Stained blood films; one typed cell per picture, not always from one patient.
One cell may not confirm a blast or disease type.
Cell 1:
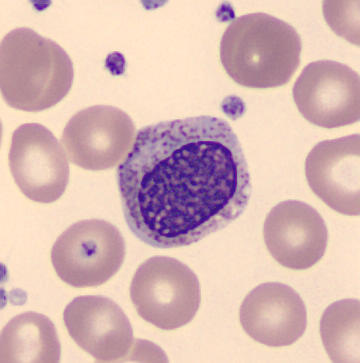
Metamyelocyte.
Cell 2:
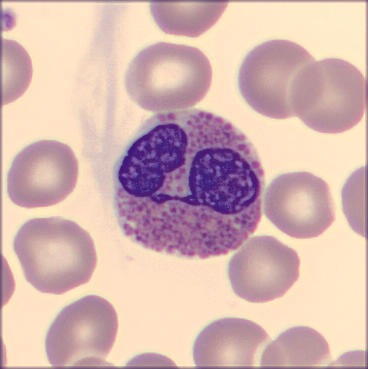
Eosinophil.
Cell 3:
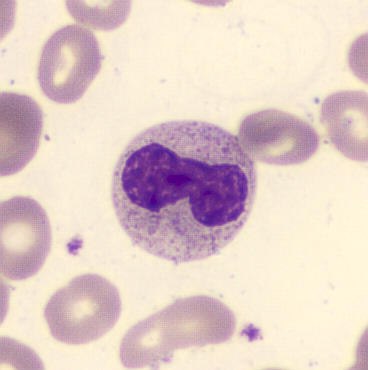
Metamyelocyte.
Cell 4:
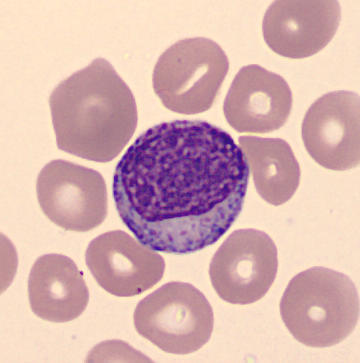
Myelocyte.
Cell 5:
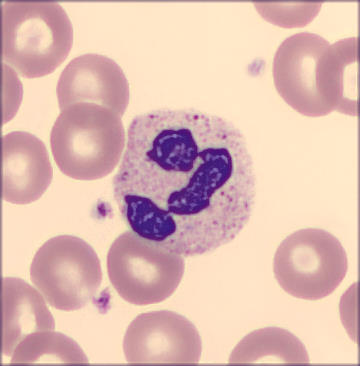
Neutrophil.
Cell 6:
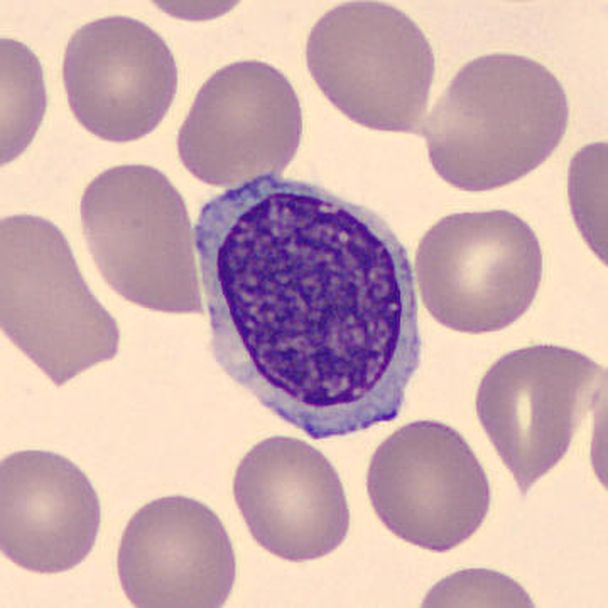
Marginal zone lymphoma cell.